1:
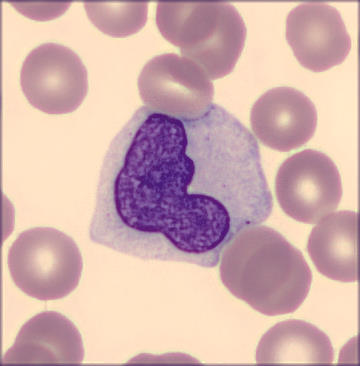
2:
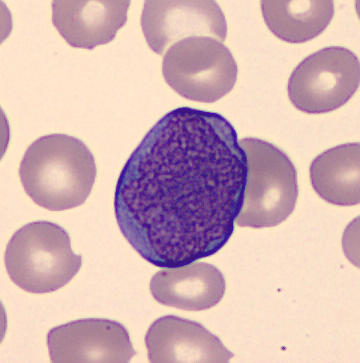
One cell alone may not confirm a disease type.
Cells from blood smears; they may come from different patients.
1: monocyte
2: myeloblast